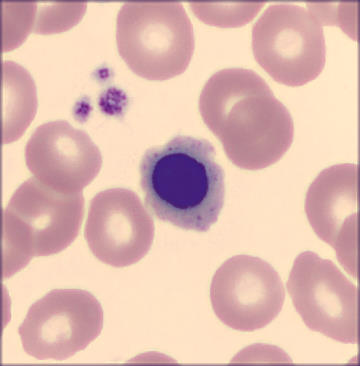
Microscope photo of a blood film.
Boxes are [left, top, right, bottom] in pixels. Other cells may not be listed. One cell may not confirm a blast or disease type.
Erythroblast: [140, 133, 225, 230]